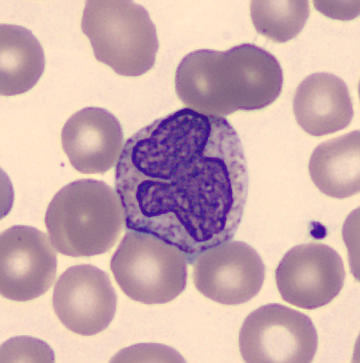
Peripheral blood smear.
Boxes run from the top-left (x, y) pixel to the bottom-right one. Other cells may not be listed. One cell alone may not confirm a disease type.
(113, 106) to (251, 263): metamyelocyte